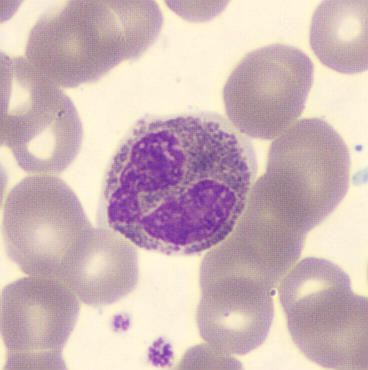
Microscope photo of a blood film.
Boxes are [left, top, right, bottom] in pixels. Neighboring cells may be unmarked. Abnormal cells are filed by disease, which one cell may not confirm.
[98, 107, 256, 259]: eosinophil